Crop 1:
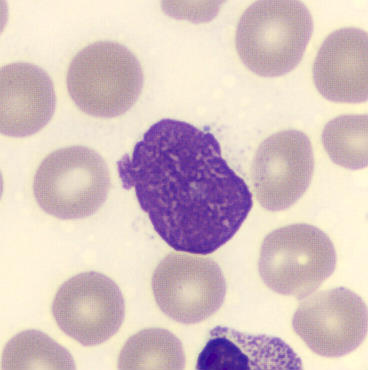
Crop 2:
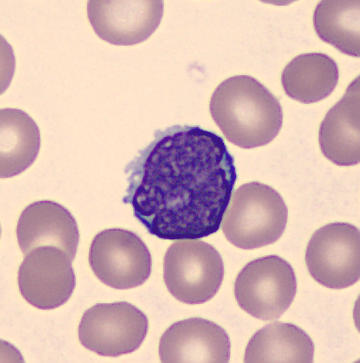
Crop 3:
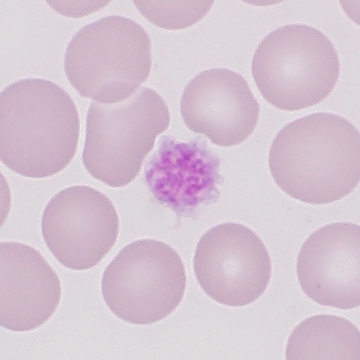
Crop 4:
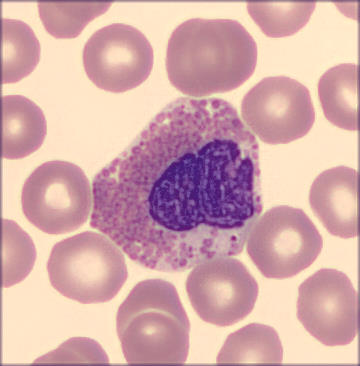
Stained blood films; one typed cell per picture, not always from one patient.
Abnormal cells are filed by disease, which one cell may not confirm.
Crop 1: lysed cell
Crop 2: lymphoblast
Crop 3: giant platelet
Crop 4: eosinophil